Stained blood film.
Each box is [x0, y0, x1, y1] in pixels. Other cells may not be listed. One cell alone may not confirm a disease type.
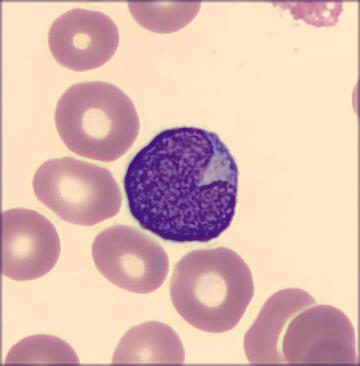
[122, 123, 240, 245]: lymphoblast